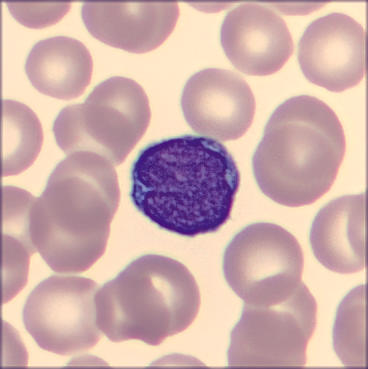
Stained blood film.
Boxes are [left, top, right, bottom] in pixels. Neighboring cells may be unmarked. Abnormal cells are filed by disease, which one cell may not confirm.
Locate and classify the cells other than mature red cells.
Lymphocyte: [127, 133, 241, 238]